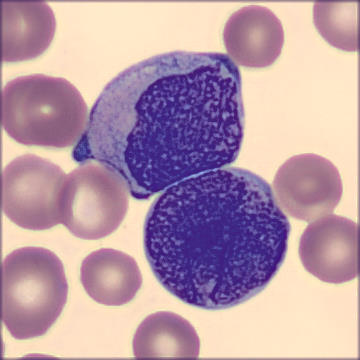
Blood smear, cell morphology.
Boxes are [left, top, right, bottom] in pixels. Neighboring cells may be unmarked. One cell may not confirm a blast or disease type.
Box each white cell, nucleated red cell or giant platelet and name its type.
Acute promyelocytic leukemia (AML-M3) cell: [82, 47, 248, 201]
Acute promyelocytic leukemia (AML-M3) cell: [141, 167, 291, 311]